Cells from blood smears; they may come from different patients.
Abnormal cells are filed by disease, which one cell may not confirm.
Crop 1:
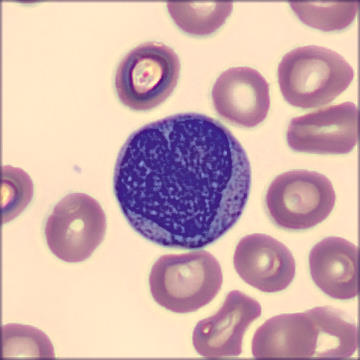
Acute promyelocytic leukemia (AML-M3) cell.
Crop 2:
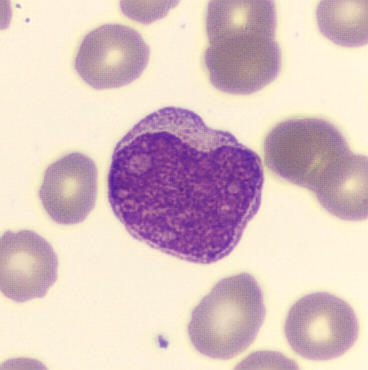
Acute promyelocytic leukemia (AML-M3) cell.
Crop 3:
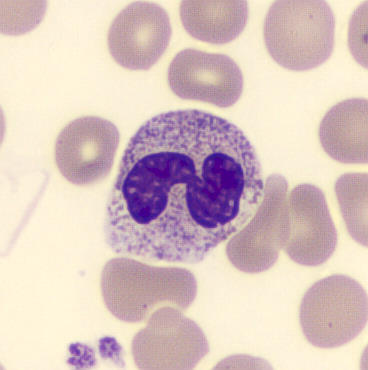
Neutrophil.